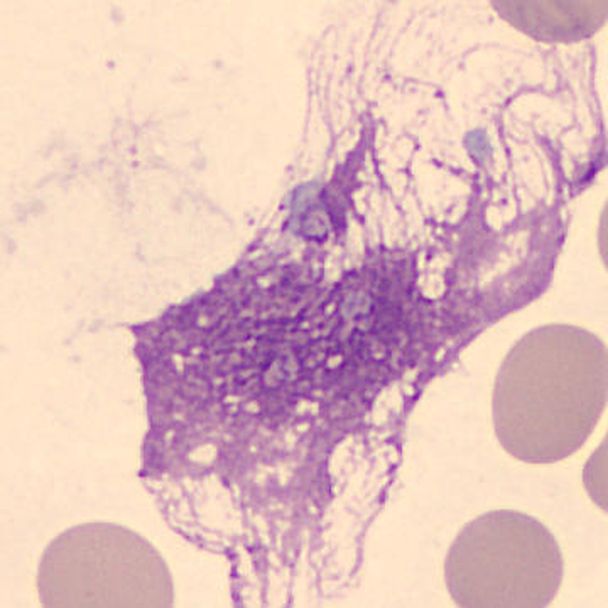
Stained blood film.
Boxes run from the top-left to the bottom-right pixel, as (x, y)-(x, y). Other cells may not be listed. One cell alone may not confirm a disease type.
Lysed cell: (129, 161)-(471, 605)